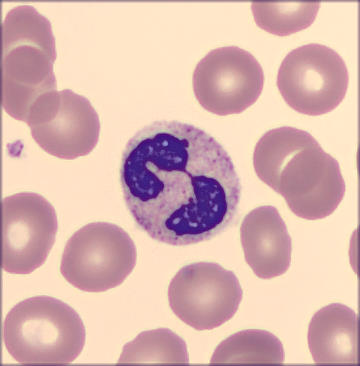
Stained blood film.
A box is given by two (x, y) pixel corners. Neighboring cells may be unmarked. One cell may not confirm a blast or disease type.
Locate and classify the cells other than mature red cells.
Neutrophil: (119, 118)-(241, 246)